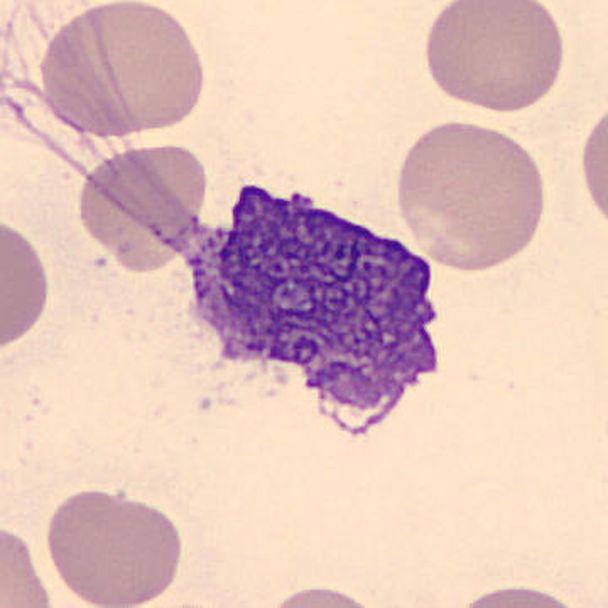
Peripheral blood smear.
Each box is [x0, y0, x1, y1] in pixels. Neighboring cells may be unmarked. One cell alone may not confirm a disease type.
Lysed cell: [187, 183, 440, 440]